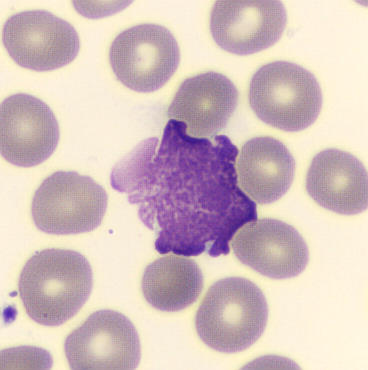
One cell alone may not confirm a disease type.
Peripheral blood smear.
Classified as a lysed cell.